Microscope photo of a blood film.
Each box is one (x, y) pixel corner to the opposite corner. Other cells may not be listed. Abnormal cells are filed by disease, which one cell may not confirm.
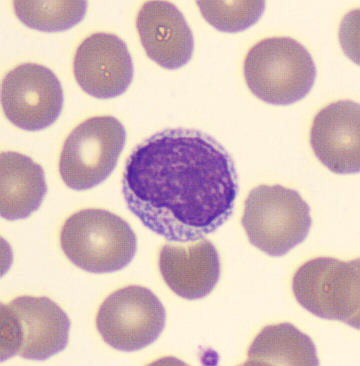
Lymphocyte: (117, 122) to (239, 241)